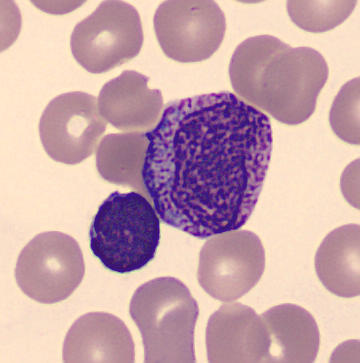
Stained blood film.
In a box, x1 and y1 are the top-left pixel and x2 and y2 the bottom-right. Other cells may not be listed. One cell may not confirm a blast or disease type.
Myelocyte: x1=139 y1=89 x2=274 y2=238